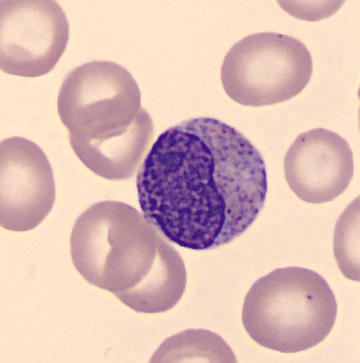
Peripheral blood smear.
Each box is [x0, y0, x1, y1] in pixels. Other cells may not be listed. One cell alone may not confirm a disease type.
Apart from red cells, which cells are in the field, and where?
Myelocyte: [135, 115, 270, 253]